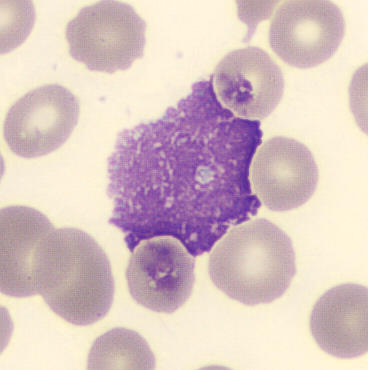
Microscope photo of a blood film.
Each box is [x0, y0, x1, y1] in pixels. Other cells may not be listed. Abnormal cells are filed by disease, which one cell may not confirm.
[103, 80, 266, 260]: lysed cell